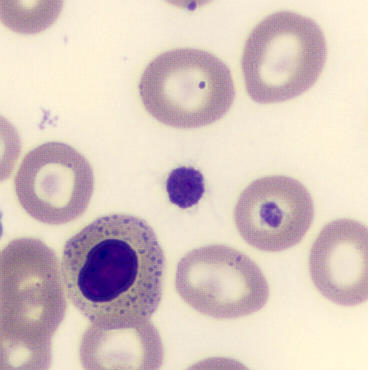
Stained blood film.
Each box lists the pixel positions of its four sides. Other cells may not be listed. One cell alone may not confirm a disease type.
left=142, top=144, right=249, bottom=260: giant platelet